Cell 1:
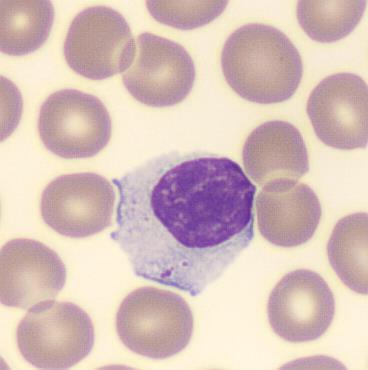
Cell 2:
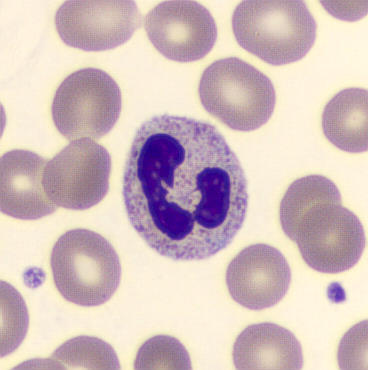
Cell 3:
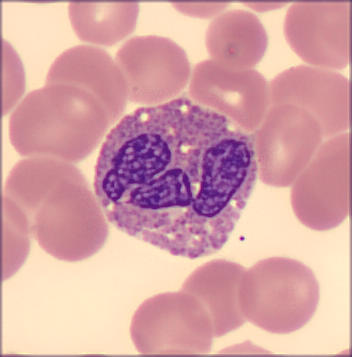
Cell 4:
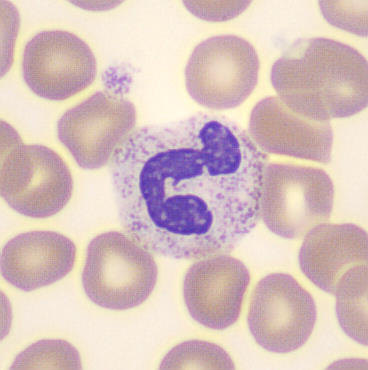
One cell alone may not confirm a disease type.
Stained blood films; one typed cell per picture, not always from one patient.
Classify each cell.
Cell 1: large granular lymphocyte
Cell 2: neutrophil
Cell 3: eosinophil
Cell 4: neutrophil